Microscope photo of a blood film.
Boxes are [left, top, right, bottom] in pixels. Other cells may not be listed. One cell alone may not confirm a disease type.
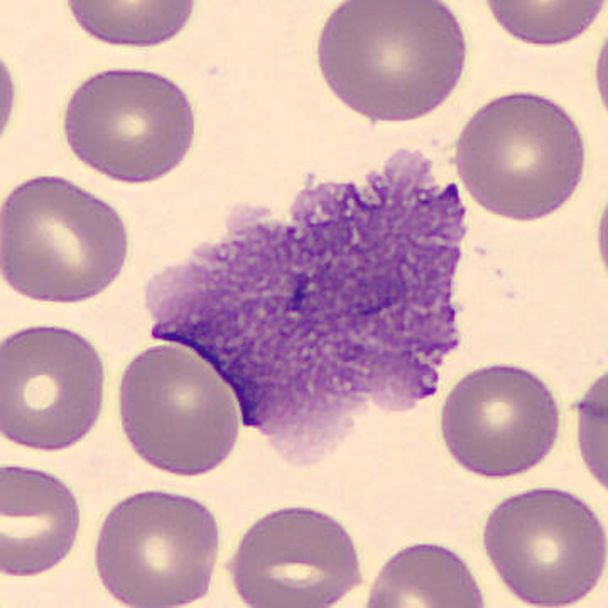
[147, 166, 472, 465]: lysed cell